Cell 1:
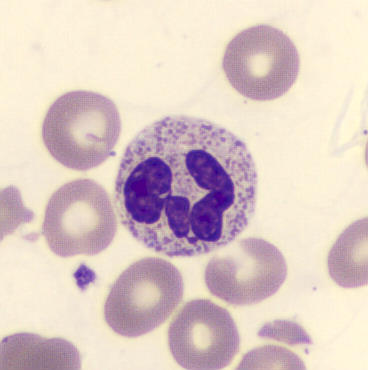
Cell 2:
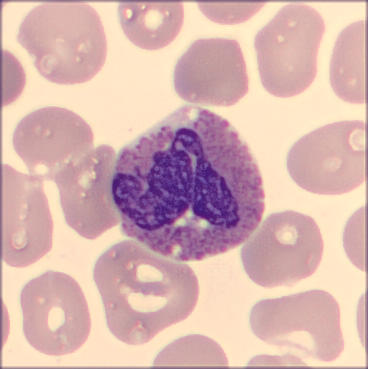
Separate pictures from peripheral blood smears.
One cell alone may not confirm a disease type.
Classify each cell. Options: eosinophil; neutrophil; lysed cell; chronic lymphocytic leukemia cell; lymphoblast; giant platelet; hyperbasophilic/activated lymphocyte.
Cell 1: neutrophil
Cell 2: eosinophil